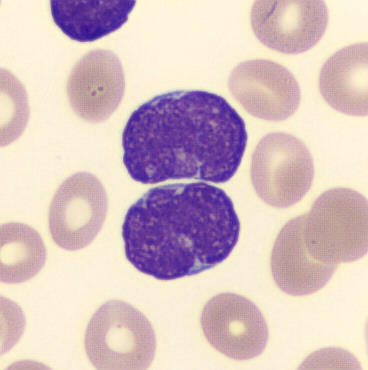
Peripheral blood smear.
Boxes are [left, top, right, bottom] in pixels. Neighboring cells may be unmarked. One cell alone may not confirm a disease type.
Mantle cell lymphoma cell: [118, 177, 242, 281]
Mantle cell lymphoma cell: [120, 84, 249, 189]